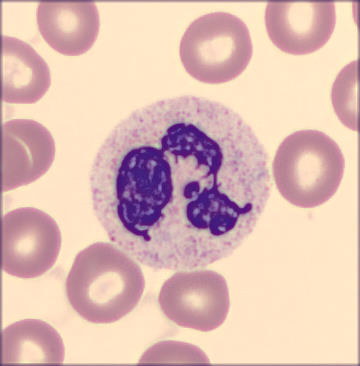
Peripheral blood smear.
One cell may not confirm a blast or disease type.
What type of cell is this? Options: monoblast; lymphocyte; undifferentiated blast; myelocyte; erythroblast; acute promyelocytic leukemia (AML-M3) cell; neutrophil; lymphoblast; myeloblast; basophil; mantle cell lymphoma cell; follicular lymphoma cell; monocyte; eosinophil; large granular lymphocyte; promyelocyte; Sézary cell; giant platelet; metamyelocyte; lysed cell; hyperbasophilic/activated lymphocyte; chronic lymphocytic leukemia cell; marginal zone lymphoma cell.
This is a neutrophil.